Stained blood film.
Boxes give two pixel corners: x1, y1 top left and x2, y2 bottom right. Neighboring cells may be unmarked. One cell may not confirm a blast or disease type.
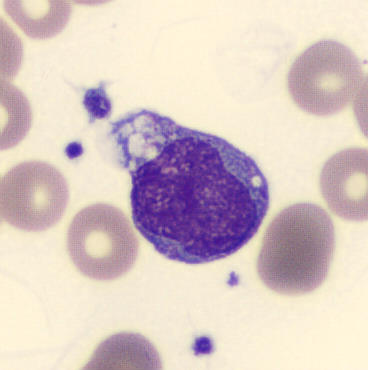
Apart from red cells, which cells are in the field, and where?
Monocyte: x1=119 y1=112 x2=272 y2=267